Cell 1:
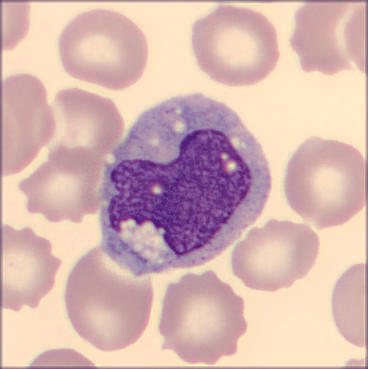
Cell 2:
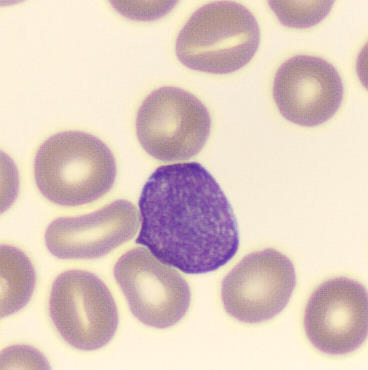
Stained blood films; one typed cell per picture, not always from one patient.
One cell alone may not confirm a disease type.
Cell 1: monocyte
Cell 2: undifferentiated blast